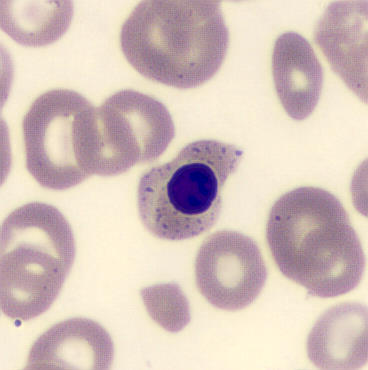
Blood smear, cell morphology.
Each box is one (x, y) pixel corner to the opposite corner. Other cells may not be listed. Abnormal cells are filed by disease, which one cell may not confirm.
Erythroblast: (135, 137) to (241, 242)